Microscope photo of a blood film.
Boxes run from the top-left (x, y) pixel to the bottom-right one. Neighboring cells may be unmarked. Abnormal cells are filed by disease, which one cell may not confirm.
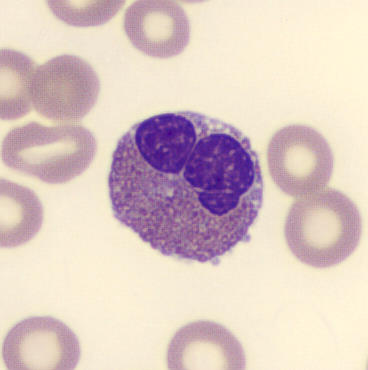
Eosinophil: (105, 107) to (268, 267)